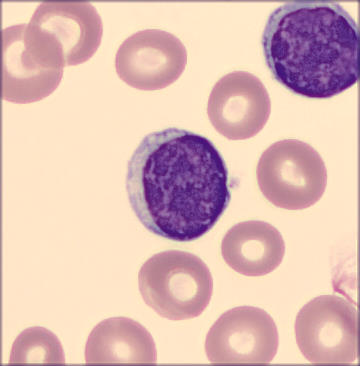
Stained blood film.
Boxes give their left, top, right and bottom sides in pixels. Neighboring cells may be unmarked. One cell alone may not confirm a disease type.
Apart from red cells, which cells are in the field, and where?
Chronic lymphocytic leukemia cell: left=125, top=124, right=230, bottom=242
Chronic lymphocytic leukemia cell: left=261, top=0, right=358, bottom=101